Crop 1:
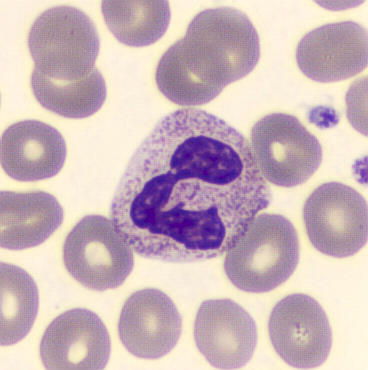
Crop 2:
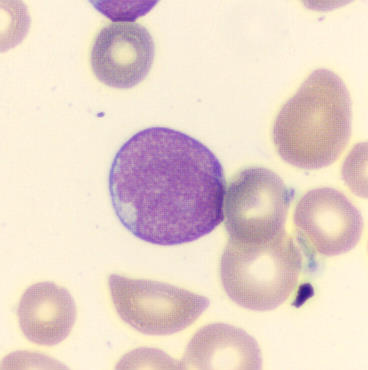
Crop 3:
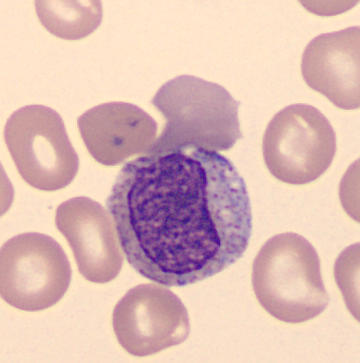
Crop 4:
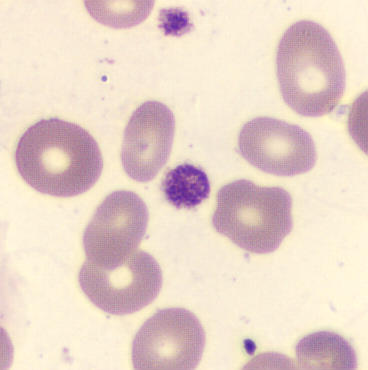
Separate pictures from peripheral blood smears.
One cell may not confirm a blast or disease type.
Crop 1: neutrophil
Crop 2: lymphoblast
Crop 3: myelocyte
Crop 4: giant platelet